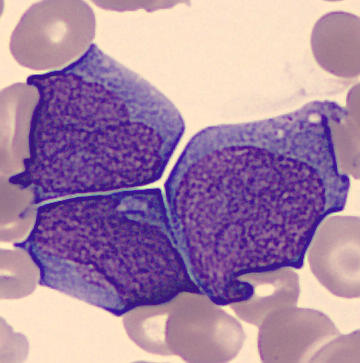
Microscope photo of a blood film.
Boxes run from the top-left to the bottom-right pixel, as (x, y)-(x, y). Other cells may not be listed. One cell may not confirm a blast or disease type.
(16, 45)-(183, 195): myeloblast
(24, 179)-(185, 302): myeloblast
(174, 98)-(340, 301): myeloblast
3 cells are marked: myeloblast (3).